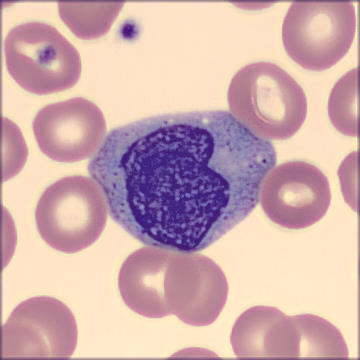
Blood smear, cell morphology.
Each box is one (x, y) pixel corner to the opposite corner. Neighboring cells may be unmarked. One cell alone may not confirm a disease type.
Monocyte: (88, 105) to (277, 253)